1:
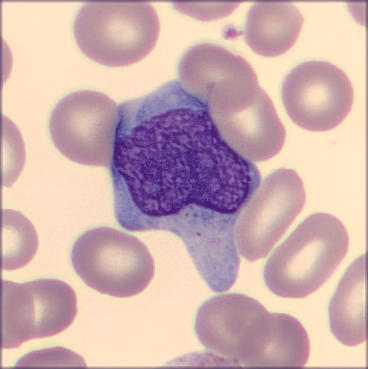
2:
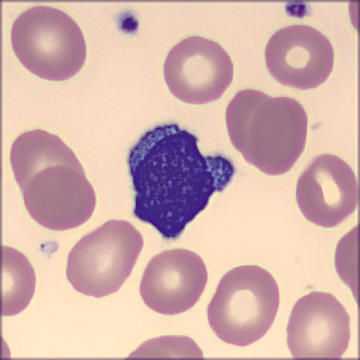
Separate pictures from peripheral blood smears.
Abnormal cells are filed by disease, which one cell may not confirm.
1: hyperbasophilic/activated lymphocyte
2: lymphocyte